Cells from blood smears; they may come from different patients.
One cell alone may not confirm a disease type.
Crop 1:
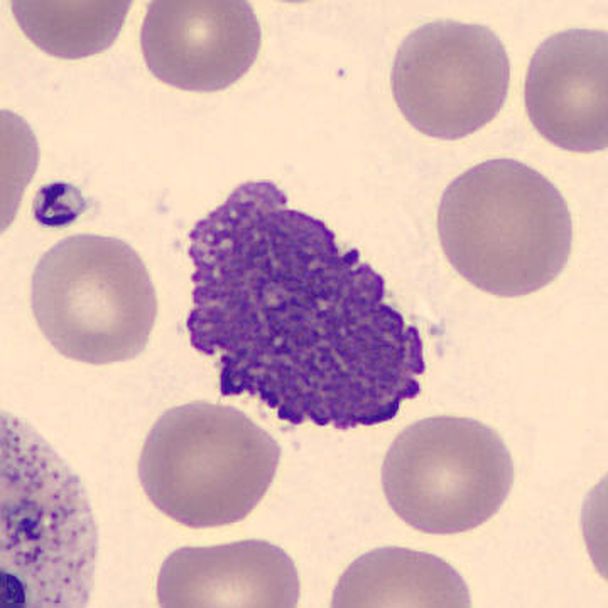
Lysed cell.
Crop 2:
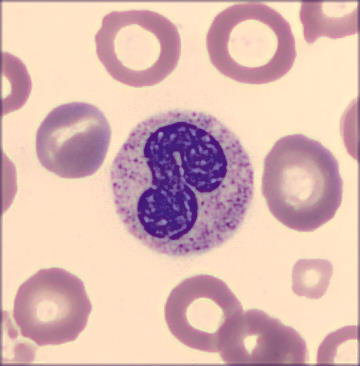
Neutrophil.
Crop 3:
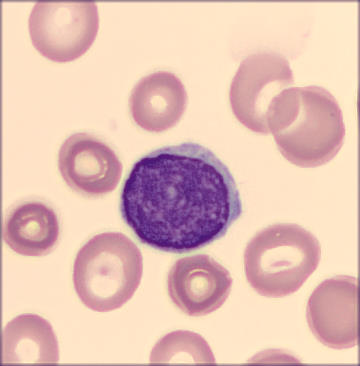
Chronic lymphocytic leukemia cell.
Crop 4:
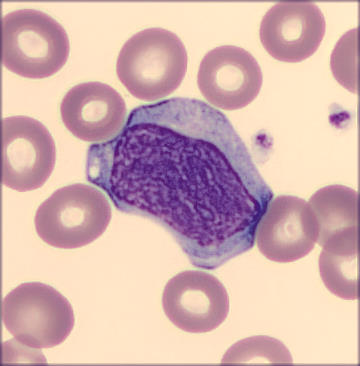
Hyperbasophilic/activated lymphocyte.